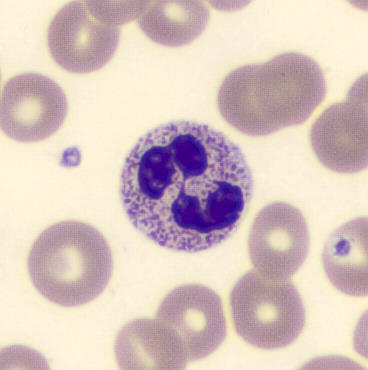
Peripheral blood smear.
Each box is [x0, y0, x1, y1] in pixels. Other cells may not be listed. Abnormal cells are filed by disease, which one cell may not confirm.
Neutrophil: [117, 117, 256, 257]